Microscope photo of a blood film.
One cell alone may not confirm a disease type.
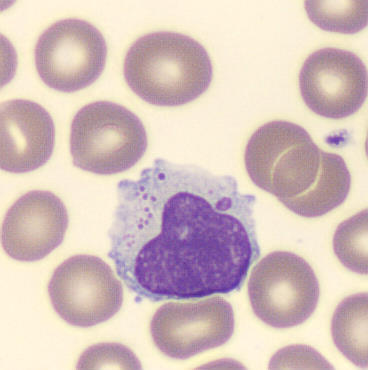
Cell type: large granular lymphocyte.